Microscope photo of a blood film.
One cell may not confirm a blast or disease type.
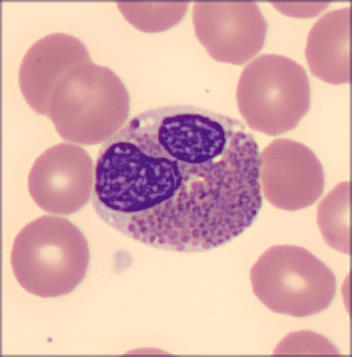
This is an eosinophil.